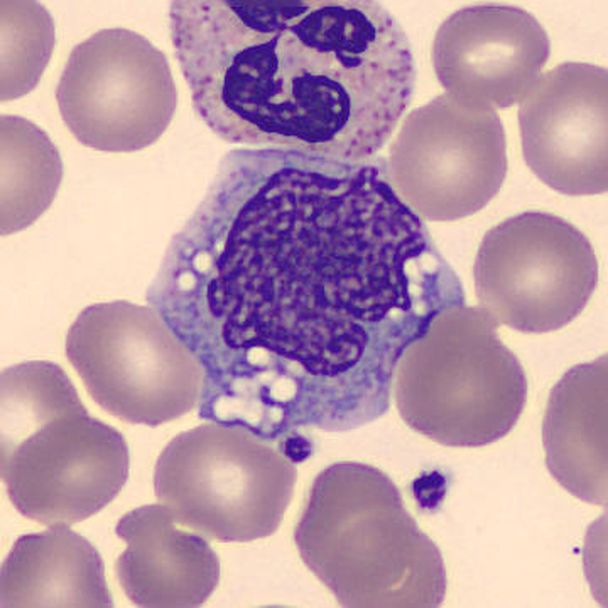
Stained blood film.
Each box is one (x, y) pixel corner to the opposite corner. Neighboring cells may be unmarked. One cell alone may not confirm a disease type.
Monocyte: (146, 143) to (464, 437)
Neutrophil: (167, 0) to (416, 181)